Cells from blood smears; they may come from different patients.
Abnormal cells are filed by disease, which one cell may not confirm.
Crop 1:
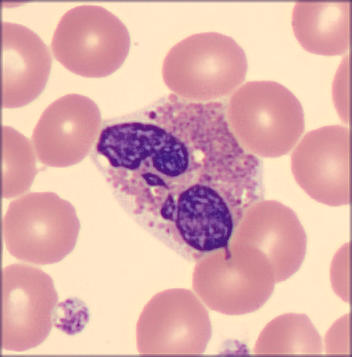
Eosinophil.
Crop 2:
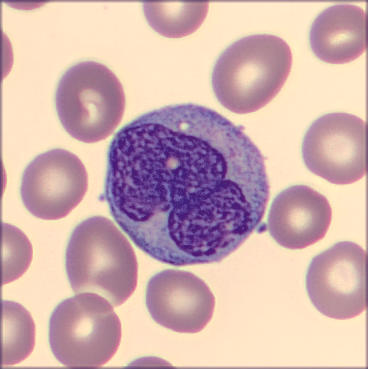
Monocyte.